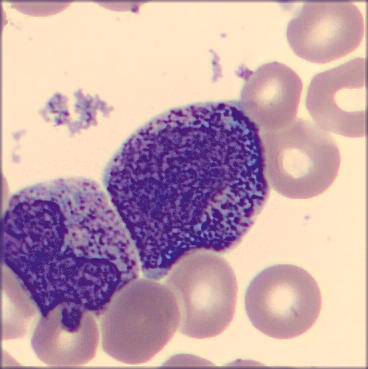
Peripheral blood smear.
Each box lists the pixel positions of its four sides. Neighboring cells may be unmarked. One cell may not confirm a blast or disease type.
Metamyelocyte: left=0, top=128, right=107, bottom=314
Promyelocyte: left=103, top=100, right=269, bottom=278